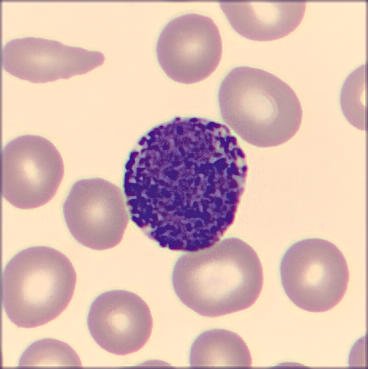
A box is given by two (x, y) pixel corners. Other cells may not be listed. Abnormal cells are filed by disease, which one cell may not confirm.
Blood smear, cell morphology.
(120, 114)-(249, 252): basophil